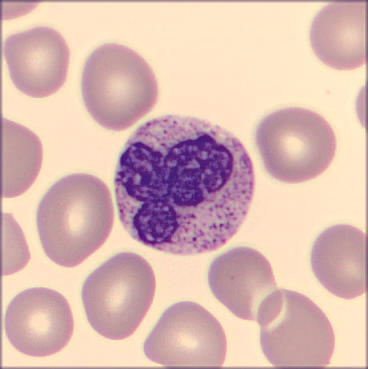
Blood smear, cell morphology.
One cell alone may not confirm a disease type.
Neutrophil.